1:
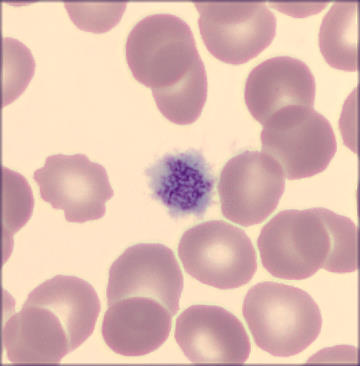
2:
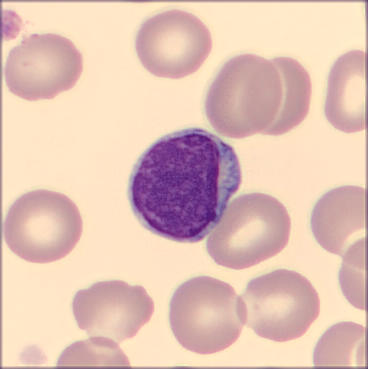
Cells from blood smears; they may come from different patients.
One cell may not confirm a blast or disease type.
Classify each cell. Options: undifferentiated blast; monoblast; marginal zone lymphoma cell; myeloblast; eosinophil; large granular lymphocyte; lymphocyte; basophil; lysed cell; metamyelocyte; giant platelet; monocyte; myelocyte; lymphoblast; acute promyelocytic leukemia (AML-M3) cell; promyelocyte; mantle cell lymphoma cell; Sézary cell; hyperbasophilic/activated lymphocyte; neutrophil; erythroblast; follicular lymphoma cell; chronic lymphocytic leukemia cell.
1: giant platelet
2: lymphocyte